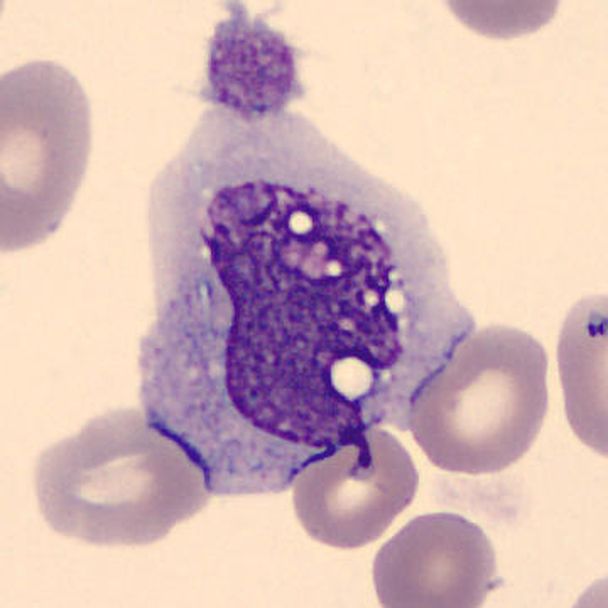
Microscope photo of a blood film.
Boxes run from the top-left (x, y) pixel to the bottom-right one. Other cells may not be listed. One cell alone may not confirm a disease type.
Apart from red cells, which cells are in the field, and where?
Monocyte: (135, 105) to (465, 500)